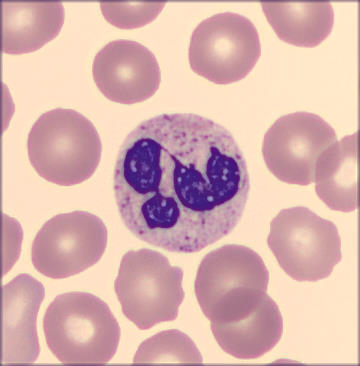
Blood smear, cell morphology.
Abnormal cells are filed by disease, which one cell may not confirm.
This is a neutrophil.